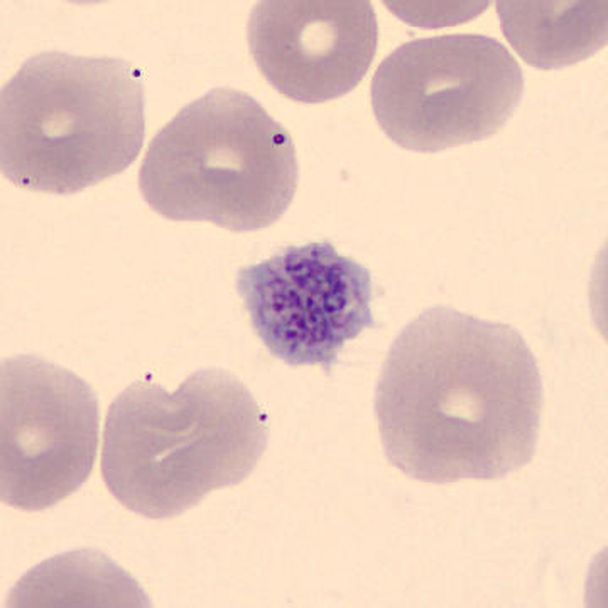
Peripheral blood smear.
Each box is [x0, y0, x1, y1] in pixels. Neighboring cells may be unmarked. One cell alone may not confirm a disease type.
Giant platelet: [236, 241, 379, 366]